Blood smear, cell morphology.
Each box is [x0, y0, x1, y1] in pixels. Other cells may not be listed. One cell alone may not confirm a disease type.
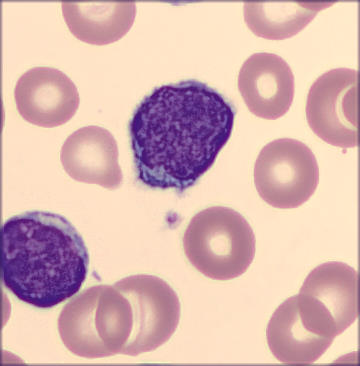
Chronic lymphocytic leukemia cell: [0, 208, 89, 310]
Chronic lymphocytic leukemia cell: [126, 77, 235, 193]